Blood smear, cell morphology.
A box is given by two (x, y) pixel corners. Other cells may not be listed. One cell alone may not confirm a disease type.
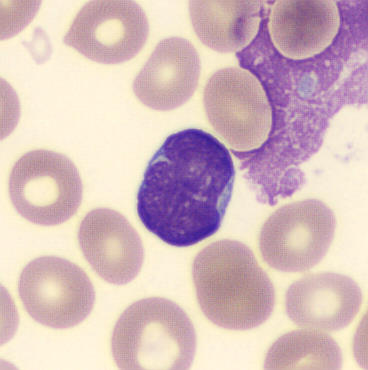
Mantle cell lymphoma cell: (134, 125)-(237, 249)
Lysed cell: (248, 10)-(359, 188)